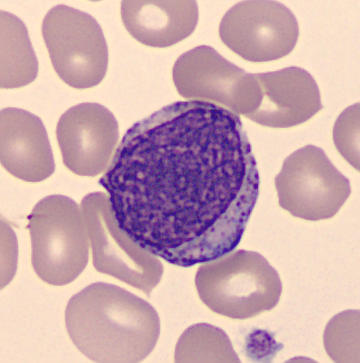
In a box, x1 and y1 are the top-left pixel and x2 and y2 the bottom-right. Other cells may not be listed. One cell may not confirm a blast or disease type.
Microscope photo of a blood film.
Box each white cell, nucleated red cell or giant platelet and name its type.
Promyelocyte: x1=100 y1=98 x2=260 y2=268